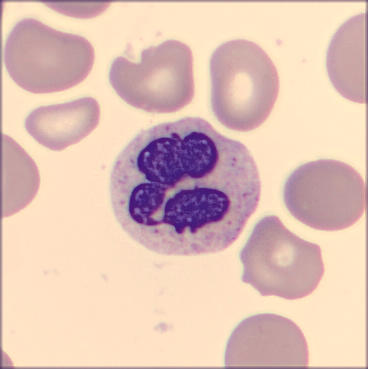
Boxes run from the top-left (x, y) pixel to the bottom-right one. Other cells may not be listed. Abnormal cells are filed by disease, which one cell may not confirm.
Microscope photo of a blood film.
Neutrophil: (107, 116) to (261, 260)